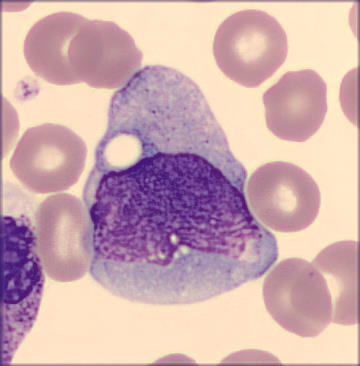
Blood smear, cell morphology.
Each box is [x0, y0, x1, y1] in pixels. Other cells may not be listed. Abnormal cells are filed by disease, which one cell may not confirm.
[83, 59, 267, 311]: monocyte